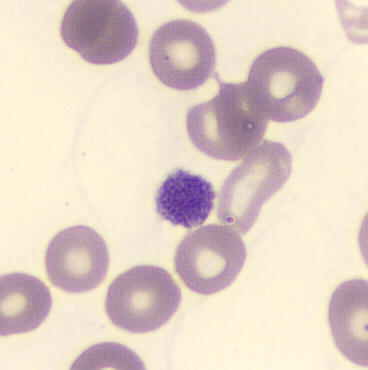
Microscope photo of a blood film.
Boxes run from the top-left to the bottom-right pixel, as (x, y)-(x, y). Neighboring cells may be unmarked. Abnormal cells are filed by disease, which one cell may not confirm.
Giant platelet: (152, 166)-(215, 228)